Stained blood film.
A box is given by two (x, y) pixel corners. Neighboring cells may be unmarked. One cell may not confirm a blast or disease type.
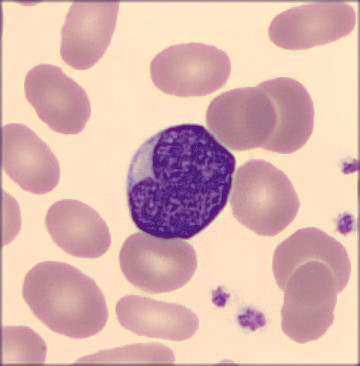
Lymphoblast: (125, 120)-(235, 240)